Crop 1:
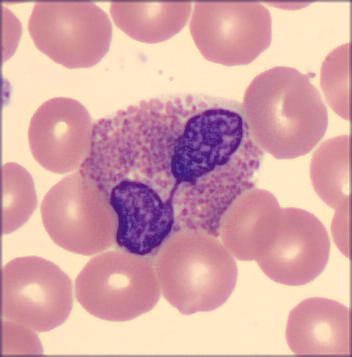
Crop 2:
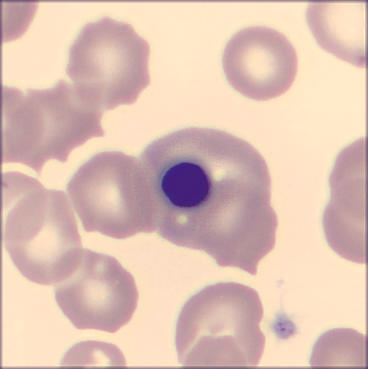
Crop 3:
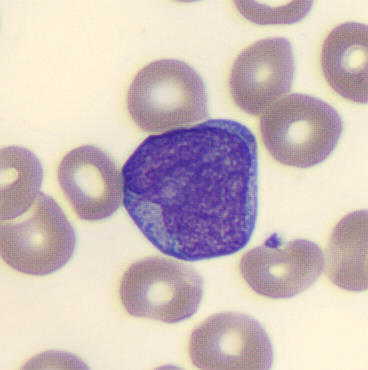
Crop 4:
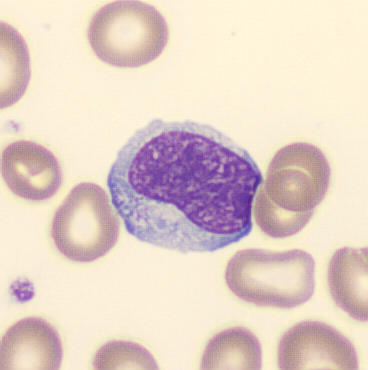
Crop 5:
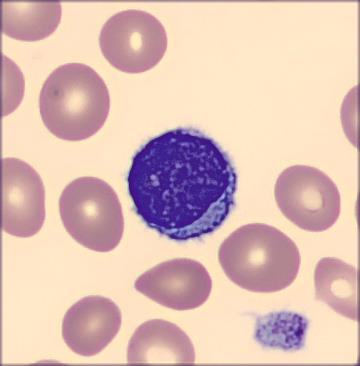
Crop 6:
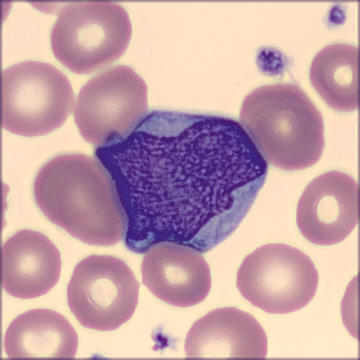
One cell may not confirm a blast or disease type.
Stained blood films; one typed cell per picture, not always from one patient.
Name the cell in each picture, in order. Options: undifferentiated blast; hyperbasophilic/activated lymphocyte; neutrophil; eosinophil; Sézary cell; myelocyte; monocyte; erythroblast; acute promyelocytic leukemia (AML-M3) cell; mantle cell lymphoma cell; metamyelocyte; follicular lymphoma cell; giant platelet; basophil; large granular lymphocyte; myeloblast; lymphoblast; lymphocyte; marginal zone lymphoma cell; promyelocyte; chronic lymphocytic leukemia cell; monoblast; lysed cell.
Crop 1: eosinophil
Crop 2: erythroblast
Crop 3: myeloblast
Crop 4: hyperbasophilic/activated lymphocyte
Crop 5: lymphocyte
Crop 6: myeloblast